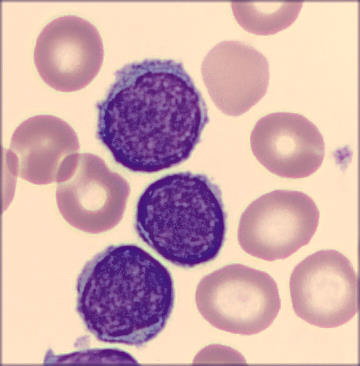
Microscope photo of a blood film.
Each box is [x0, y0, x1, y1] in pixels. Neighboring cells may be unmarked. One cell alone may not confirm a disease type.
3 cells are marked: chronic lymphocytic leukemia cell (3).
Chronic lymphocytic leukemia cell: [75, 242, 174, 348]
Chronic lymphocytic leukemia cell: [95, 57, 207, 174]
Chronic lymphocytic leukemia cell: [133, 170, 227, 266]